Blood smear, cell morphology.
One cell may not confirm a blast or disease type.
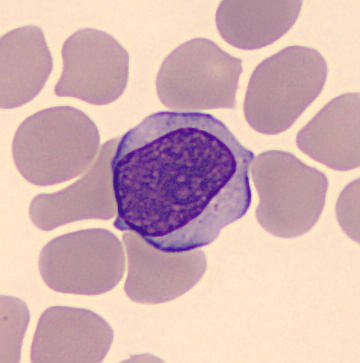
Hyperbasophilic/activated lymphocyte.